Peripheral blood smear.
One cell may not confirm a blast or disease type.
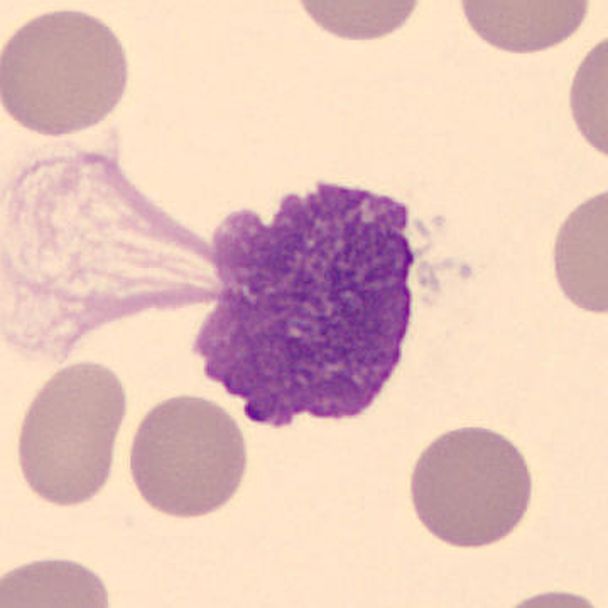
The cell is a lysed cell.